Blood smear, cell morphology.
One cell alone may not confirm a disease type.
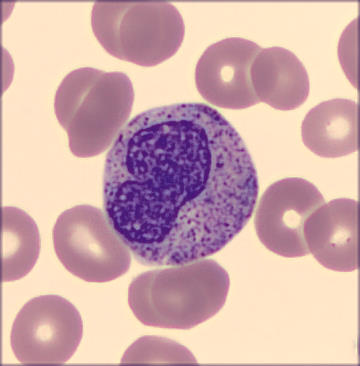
Cell type: metamyelocyte.